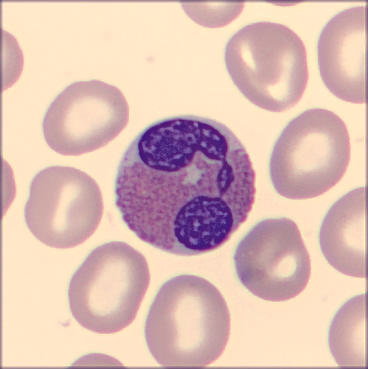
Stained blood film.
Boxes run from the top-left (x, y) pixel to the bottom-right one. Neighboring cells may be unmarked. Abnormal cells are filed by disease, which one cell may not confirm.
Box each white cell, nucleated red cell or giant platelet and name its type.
Eosinophil: (112, 114) to (256, 259)